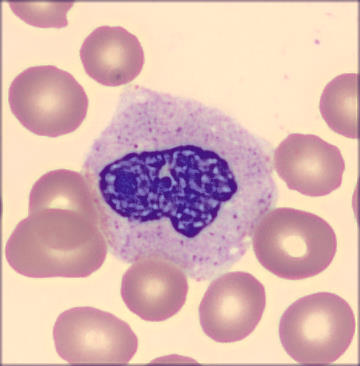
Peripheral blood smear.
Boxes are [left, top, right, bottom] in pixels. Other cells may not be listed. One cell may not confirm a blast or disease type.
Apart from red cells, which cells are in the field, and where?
Metamyelocyte: [82, 85, 271, 285]